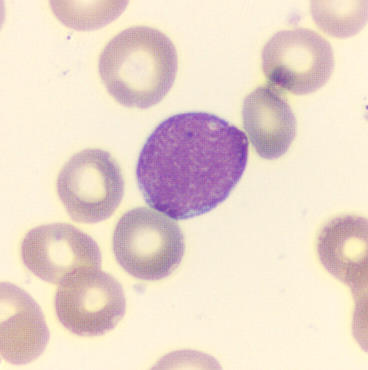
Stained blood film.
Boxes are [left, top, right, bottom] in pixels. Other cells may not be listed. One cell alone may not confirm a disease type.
Lymphoblast: [132, 106, 250, 222]